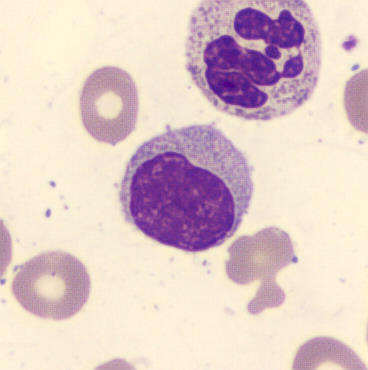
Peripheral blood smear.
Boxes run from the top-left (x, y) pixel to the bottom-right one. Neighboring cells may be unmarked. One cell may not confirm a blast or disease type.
Lymphocyte: (118, 121) to (257, 255)
Neutrophil: (175, 0) to (323, 101)